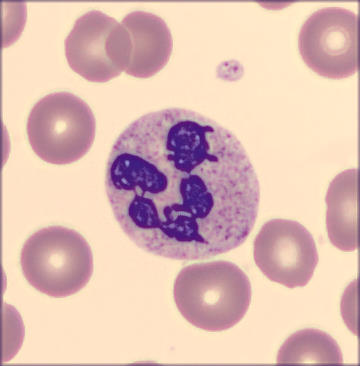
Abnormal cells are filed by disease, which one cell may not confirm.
Stained blood film.
The cell is a neutrophil.